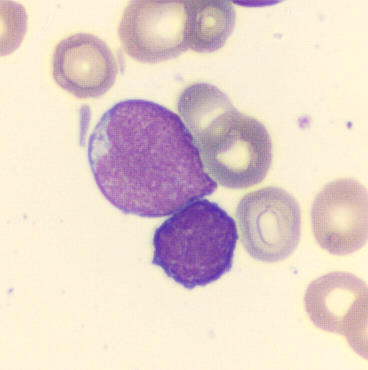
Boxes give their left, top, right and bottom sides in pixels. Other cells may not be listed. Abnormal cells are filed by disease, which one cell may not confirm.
Microscope photo of a blood film.
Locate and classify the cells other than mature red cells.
Lymphoblast: left=86, top=97, right=214, bottom=219
Lymphocyte: left=146, top=200, right=226, bottom=270